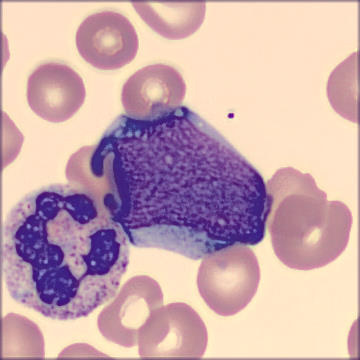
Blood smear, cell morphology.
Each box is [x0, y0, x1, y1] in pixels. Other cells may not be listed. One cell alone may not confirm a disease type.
[87, 101, 270, 261]: lymphoblast